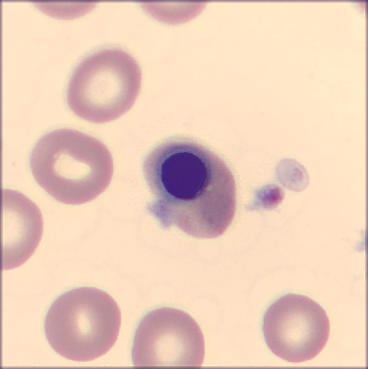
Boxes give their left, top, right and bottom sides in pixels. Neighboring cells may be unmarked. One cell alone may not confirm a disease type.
Peripheral blood smear.
left=144, top=137, right=236, bottom=239: erythroblast